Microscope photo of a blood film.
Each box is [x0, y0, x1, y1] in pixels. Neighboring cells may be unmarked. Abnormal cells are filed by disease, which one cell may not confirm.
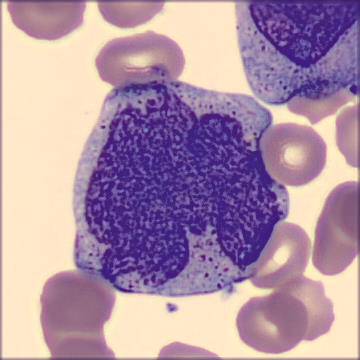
Acute promyelocytic leukemia (AML-M3) cell: [72, 76, 287, 298]
Acute promyelocytic leukemia (AML-M3) cell: [249, 12, 351, 138]